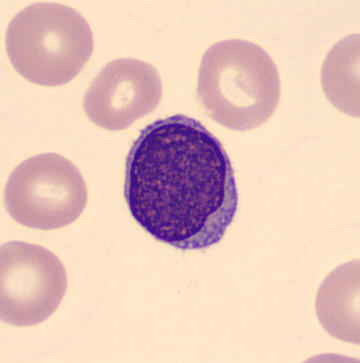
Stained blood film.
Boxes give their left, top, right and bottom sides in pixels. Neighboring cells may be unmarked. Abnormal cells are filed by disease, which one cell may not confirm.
Marginal zone lymphoma cell: left=122, top=114, right=239, bottom=253